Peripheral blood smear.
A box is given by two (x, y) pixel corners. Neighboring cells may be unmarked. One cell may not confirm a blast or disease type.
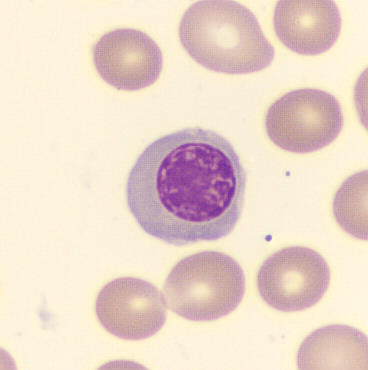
Erythroblast: (125, 124)-(248, 246)